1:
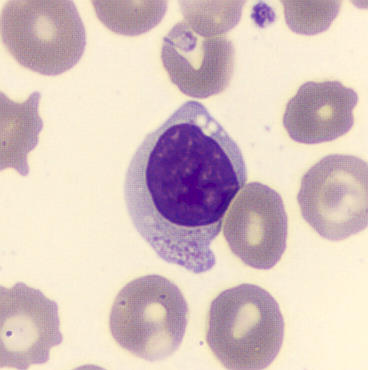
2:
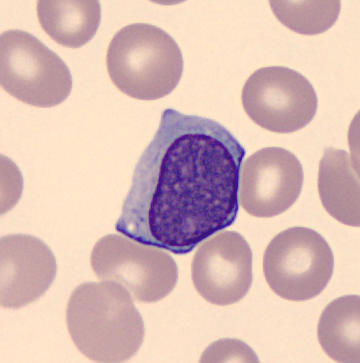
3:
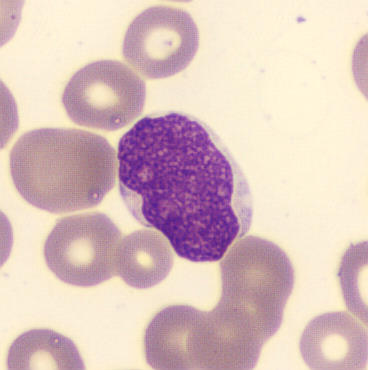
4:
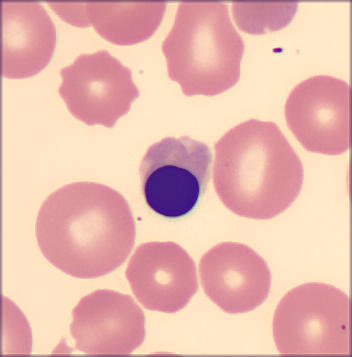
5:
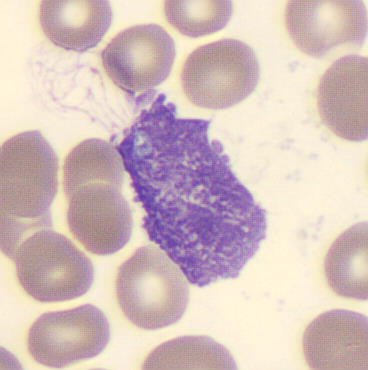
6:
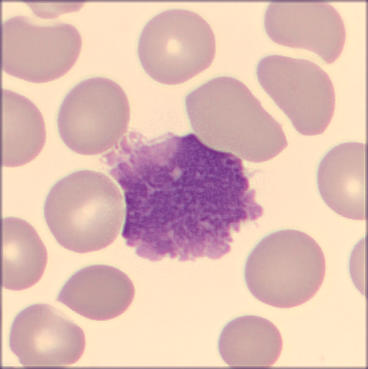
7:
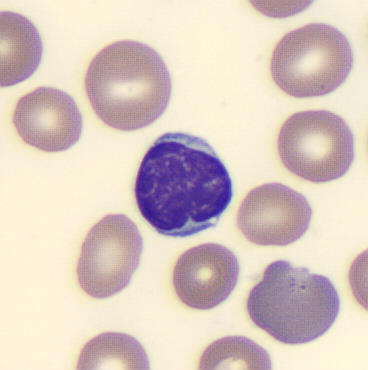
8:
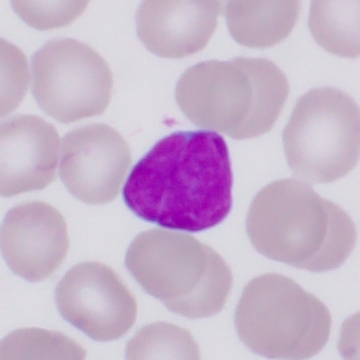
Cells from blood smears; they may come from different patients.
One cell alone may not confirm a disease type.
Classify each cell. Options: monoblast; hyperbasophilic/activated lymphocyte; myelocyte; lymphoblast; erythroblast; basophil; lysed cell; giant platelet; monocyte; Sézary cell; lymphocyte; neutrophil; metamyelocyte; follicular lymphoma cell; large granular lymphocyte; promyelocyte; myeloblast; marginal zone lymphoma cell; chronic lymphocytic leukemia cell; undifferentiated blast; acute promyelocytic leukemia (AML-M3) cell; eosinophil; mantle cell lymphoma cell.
1: large granular lymphocyte
2: hyperbasophilic/activated lymphocyte
3: myeloblast
4: erythroblast
5: lysed cell
6: lysed cell
7: chronic lymphocytic leukemia cell
8: follicular lymphoma cell